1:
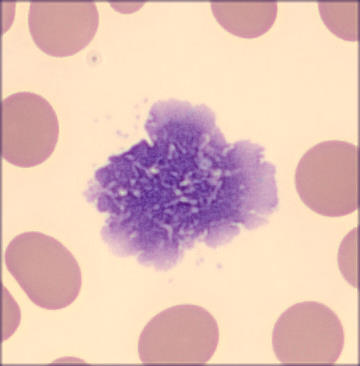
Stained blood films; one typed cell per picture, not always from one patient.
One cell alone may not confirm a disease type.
Lysed cell.
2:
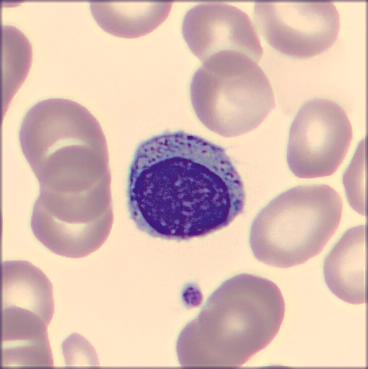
Large granular lymphocyte.